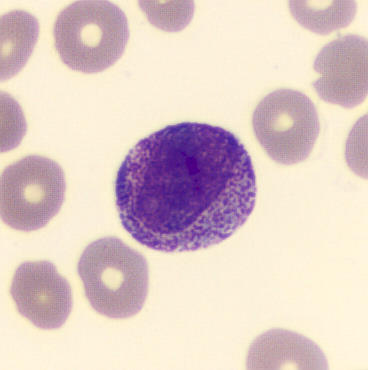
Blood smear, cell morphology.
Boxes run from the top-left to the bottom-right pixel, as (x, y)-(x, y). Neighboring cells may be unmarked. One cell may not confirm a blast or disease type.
Acute promyelocytic leukemia (AML-M3) cell or myelocyte (labeled differently on repeated readings): (112, 118)-(260, 256)